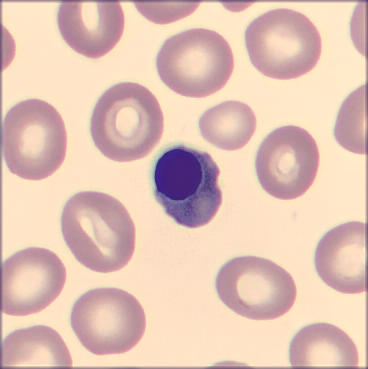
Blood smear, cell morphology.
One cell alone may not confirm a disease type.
Erythroblast.